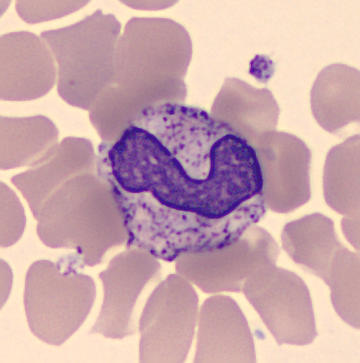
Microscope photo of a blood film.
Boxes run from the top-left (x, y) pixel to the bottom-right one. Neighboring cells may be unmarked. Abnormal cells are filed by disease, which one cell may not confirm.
Metamyelocyte: (98, 101) to (269, 264)